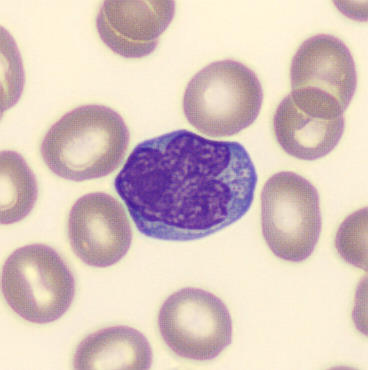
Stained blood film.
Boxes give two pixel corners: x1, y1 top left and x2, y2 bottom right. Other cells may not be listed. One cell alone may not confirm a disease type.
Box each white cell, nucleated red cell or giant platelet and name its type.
Hyperbasophilic/activated lymphocyte: x1=114 y1=124 x2=261 y2=244